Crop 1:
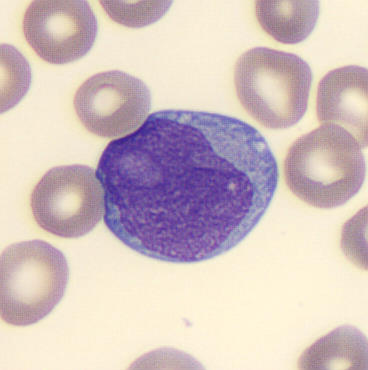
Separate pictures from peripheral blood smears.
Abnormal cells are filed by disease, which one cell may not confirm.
Myeloblast.
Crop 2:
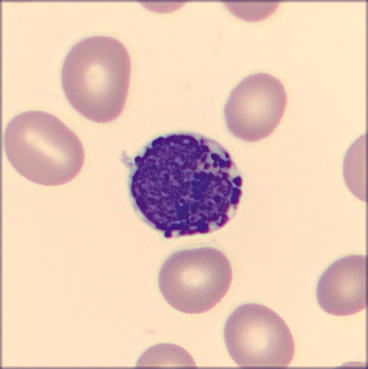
Basophil.